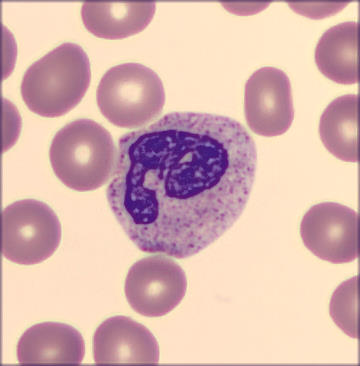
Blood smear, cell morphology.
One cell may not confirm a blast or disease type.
This is a neutrophil.